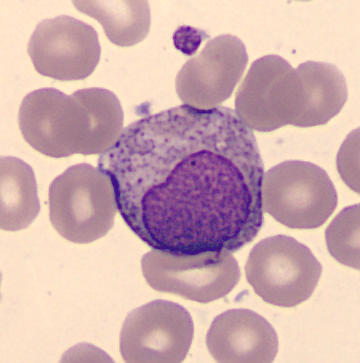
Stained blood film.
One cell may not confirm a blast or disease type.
Myelocyte.